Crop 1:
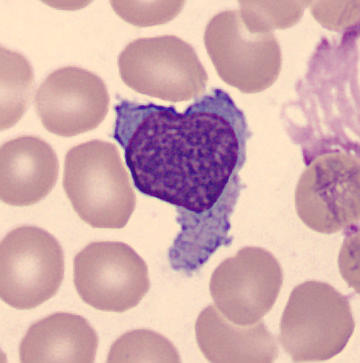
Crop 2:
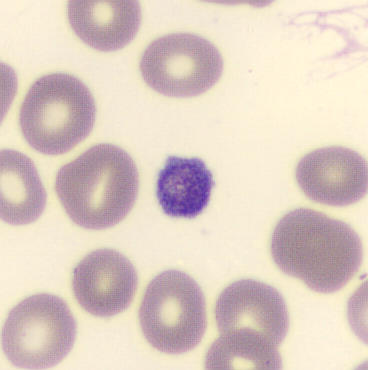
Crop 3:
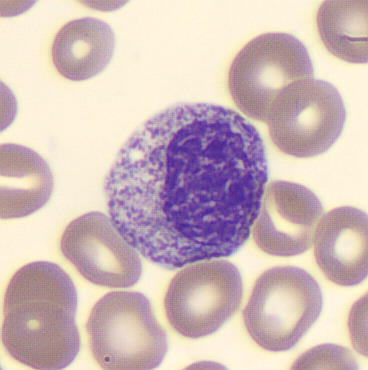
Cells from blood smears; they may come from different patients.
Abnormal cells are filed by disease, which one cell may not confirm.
Crop 1: hyperbasophilic/activated lymphocyte
Crop 2: giant platelet
Crop 3: myelocyte